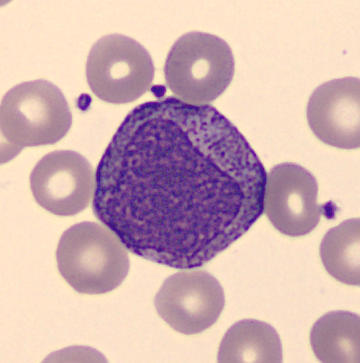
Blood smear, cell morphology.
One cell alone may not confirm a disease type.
Promyelocyte.